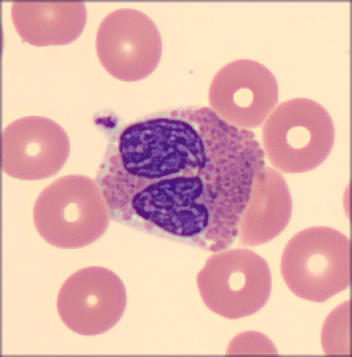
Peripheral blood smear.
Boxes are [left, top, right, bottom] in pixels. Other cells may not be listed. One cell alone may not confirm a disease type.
[97, 104, 265, 252]: eosinophil